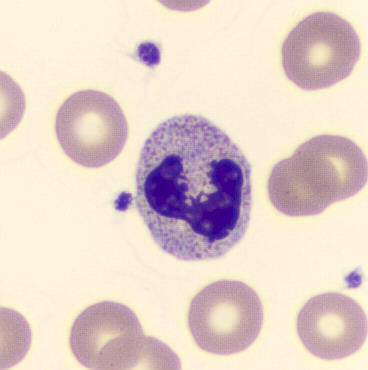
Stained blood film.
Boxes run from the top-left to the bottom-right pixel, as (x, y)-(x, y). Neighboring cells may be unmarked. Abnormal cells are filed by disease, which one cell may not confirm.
(133, 111)-(256, 264): neutrophil